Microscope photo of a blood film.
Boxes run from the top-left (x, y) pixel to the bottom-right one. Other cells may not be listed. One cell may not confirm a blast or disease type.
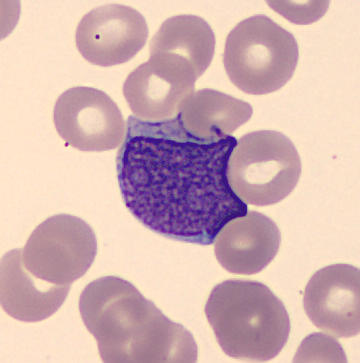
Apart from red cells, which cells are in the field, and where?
Myeloblast: (112, 109) to (246, 246)